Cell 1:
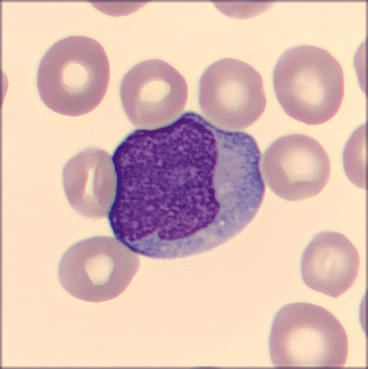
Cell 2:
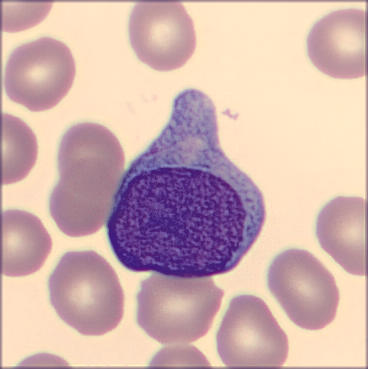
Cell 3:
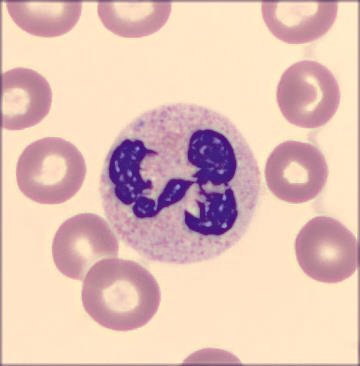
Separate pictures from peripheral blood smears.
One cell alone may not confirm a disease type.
Cell 1: myeloblast
Cell 2: myeloblast
Cell 3: neutrophil